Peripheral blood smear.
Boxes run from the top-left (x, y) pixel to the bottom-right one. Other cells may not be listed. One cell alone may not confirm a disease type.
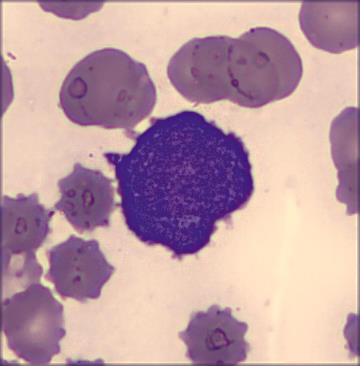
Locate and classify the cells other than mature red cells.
Acute promyelocytic leukemia (AML-M3) cell: (113, 108) to (255, 258)